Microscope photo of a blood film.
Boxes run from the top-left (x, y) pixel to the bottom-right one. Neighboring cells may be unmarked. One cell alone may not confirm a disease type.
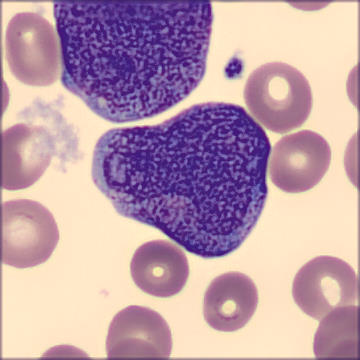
(32, 0) to (219, 100): monocyte
(90, 100) to (272, 260): acute promyelocytic leukemia (AML-M3) cell